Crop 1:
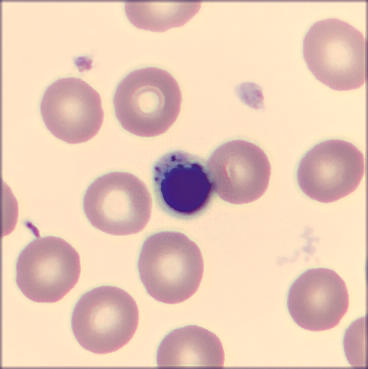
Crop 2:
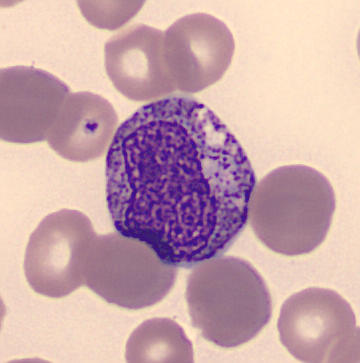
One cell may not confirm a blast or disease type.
Stained blood films; one typed cell per picture, not always from one patient.
Crop 1: erythroblast
Crop 2: promyelocyte